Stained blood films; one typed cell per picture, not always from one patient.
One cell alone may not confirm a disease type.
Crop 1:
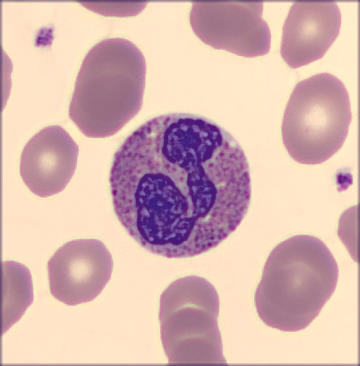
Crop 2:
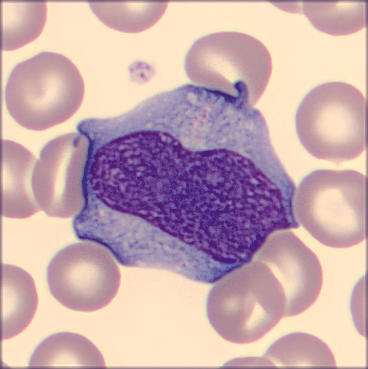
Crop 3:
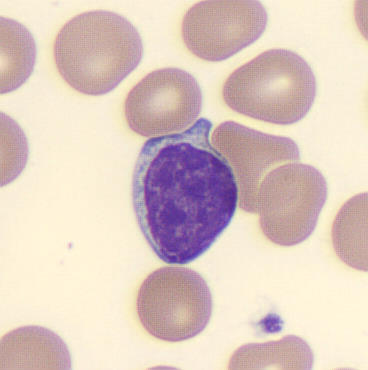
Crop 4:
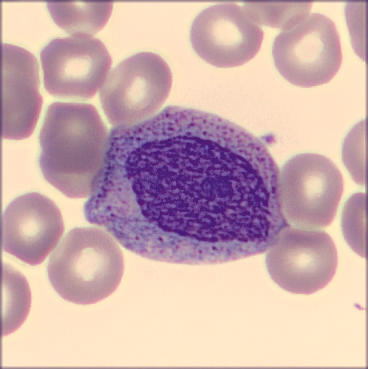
Crop 1: eosinophil
Crop 2: hyperbasophilic/activated lymphocyte
Crop 3: chronic lymphocytic leukemia cell
Crop 4: myelocyte